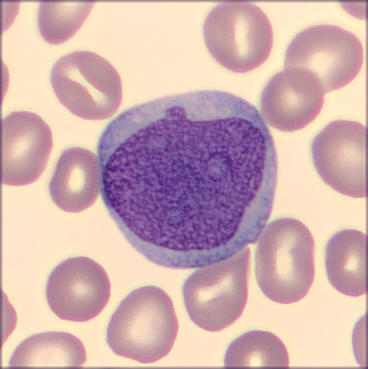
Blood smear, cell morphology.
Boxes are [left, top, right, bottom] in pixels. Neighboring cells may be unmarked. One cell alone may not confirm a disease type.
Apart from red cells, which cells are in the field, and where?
Monoblast: [94, 87, 279, 271]